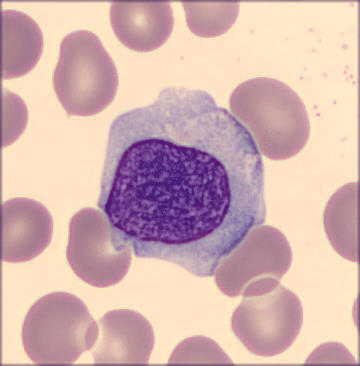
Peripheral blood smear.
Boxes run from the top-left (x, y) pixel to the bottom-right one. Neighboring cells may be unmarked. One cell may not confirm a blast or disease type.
Hyperbasophilic/activated lymphocyte: (98, 88) to (264, 280)